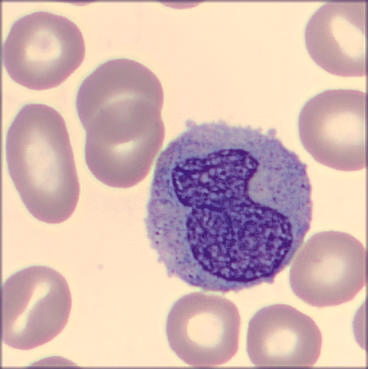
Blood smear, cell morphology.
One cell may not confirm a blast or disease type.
Cell type: monocyte.